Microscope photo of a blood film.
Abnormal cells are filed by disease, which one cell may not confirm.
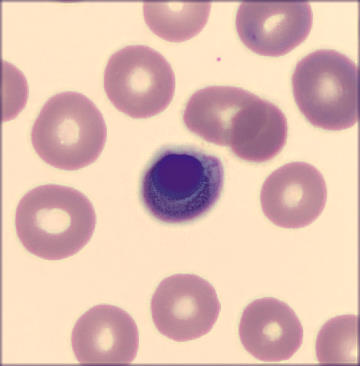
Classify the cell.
Erythroblast.